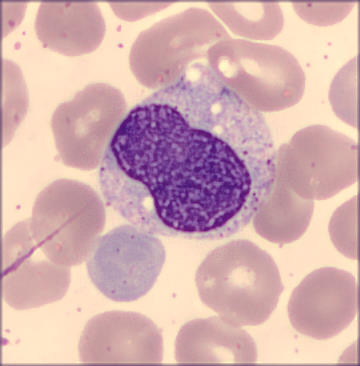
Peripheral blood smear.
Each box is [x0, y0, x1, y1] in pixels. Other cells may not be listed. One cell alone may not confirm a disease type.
Monocyte: [98, 72, 276, 243]